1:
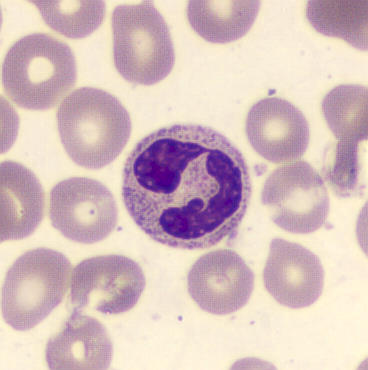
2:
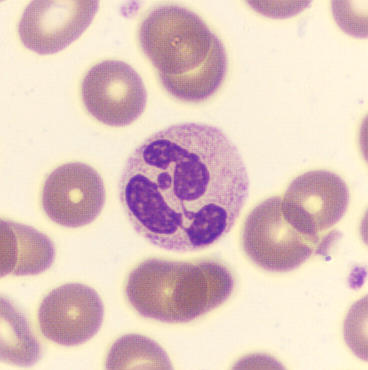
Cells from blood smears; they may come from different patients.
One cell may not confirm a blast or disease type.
1: neutrophil
2: neutrophil